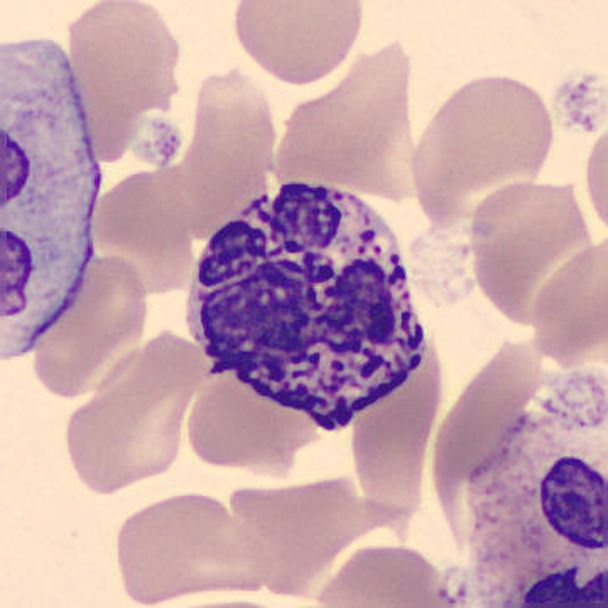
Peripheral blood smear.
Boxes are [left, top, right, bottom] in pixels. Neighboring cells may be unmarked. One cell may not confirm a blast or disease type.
[169, 169, 416, 421]: basophil